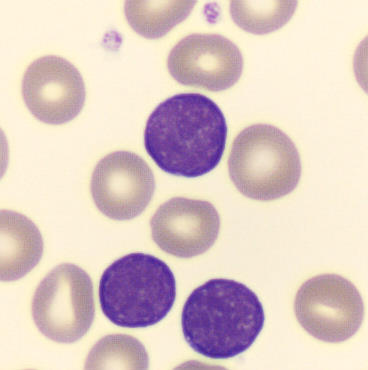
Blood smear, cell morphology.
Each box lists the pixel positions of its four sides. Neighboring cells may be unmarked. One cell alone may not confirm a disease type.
3 cells are marked: follicular lymphoma cell (3).
Follicular lymphoma cell: left=95, top=249, right=179, bottom=329
Follicular lymphoma cell: left=142, top=90, right=229, bottom=179
Follicular lymphoma cell: left=179, top=275, right=265, bottom=360